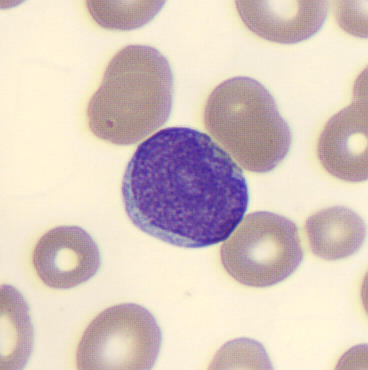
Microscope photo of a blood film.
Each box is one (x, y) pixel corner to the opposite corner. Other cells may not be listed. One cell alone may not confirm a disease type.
Undifferentiated blast: (119, 123) to (252, 253)